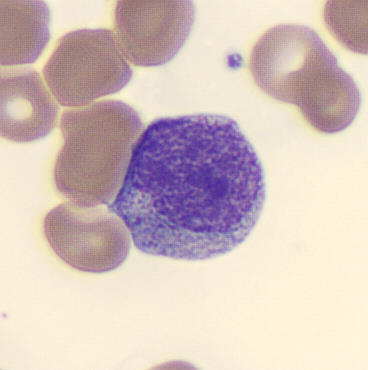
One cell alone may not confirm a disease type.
Peripheral blood smear.
Promyelocyte.